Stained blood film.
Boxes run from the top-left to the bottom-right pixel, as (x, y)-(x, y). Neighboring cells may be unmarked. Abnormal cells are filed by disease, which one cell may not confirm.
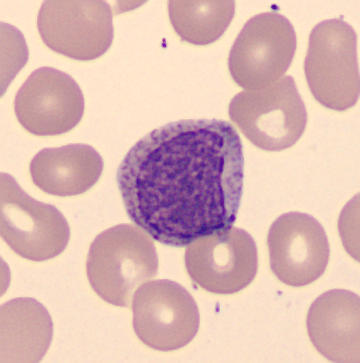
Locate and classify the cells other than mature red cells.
Myelocyte: (116, 116)-(247, 247)